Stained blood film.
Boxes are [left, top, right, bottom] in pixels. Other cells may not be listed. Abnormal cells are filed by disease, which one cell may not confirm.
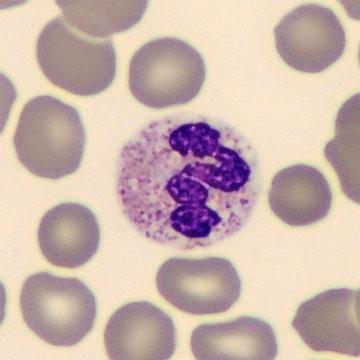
[111, 112, 263, 254]: neutrophil